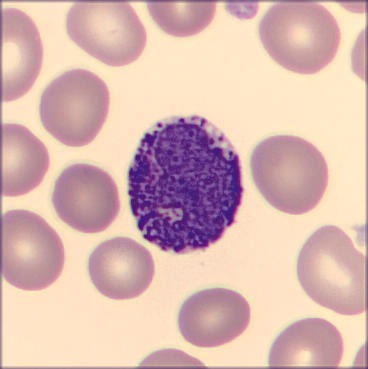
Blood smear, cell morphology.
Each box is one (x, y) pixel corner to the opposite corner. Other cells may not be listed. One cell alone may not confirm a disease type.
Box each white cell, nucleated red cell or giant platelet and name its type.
Basophil: (124, 112) to (245, 254)